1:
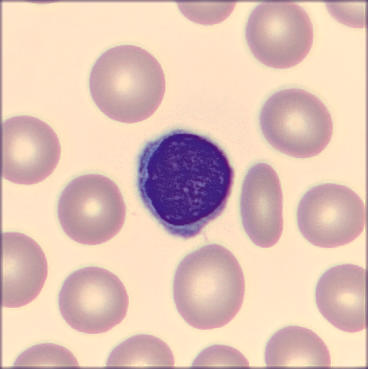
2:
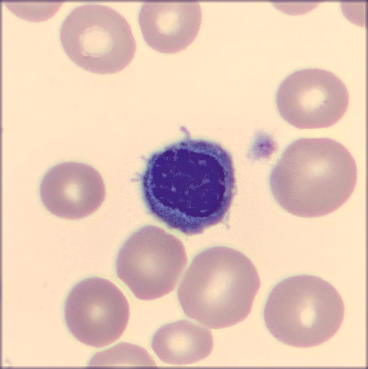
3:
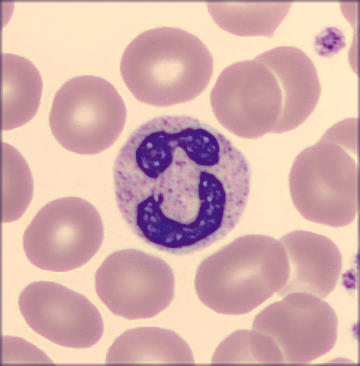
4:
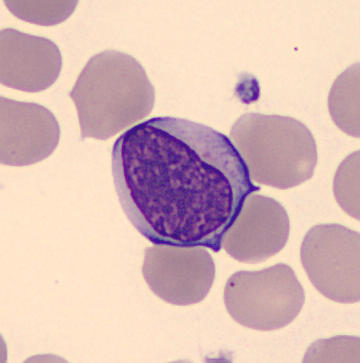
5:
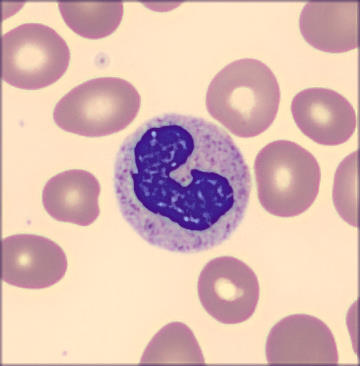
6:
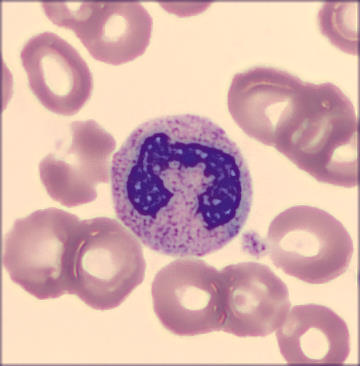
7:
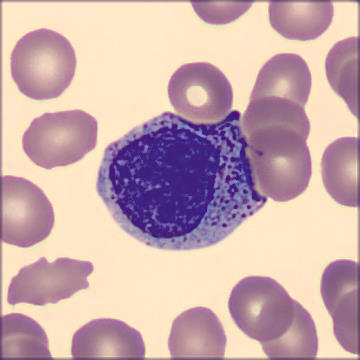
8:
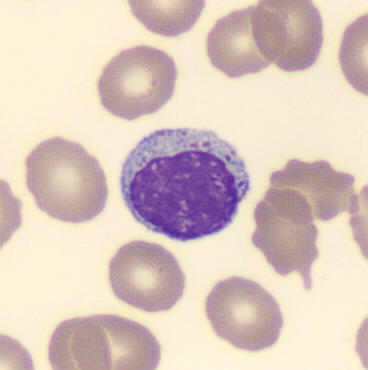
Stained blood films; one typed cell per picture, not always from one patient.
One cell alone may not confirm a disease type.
1: chronic lymphocytic leukemia cell
2: erythroblast
3: neutrophil
4: hyperbasophilic/activated lymphocyte
5: neutrophil
6: neutrophil
7: acute promyelocytic leukemia (AML-M3) cell
8: large granular lymphocyte